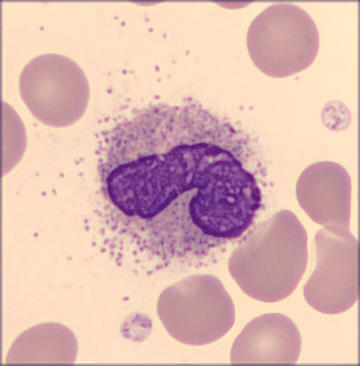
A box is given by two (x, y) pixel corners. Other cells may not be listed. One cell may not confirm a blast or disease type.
Microscope photo of a blood film.
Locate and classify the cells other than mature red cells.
Lysed cell: (93, 98)-(266, 276)